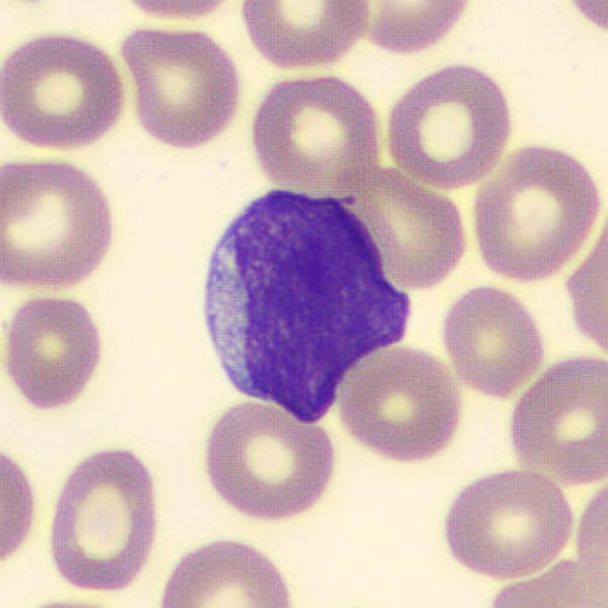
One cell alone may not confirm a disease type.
Microscope photo of a blood film.
This is a myeloblast.